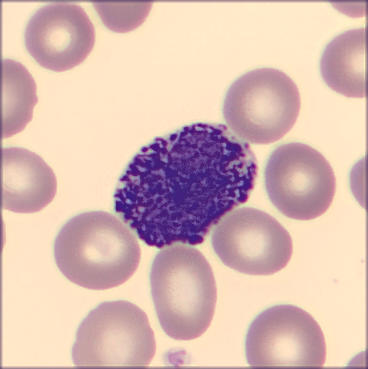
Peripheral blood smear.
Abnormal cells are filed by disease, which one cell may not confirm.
Basophil.